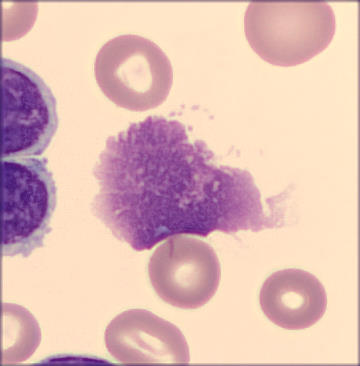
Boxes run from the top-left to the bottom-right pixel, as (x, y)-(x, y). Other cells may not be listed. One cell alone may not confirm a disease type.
Peripheral blood smear.
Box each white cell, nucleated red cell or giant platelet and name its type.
Chronic lymphocytic leukemia cell: (0, 52)-(58, 241)
Chronic lymphocytic leukemia cell: (0, 153)-(58, 259)
Lysed cell: (97, 114)-(253, 237)
3 cells are marked: chronic lymphocytic leukemia cell (2) and lysed cell (1).